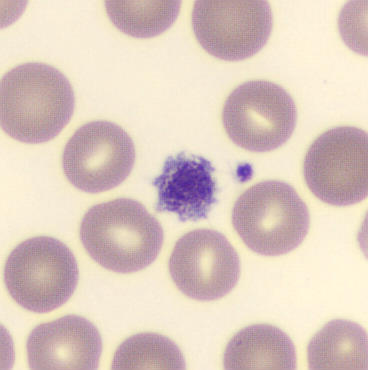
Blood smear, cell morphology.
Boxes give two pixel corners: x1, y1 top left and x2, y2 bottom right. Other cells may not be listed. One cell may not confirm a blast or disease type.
x1=153 y1=153 x2=219 y2=220: giant platelet